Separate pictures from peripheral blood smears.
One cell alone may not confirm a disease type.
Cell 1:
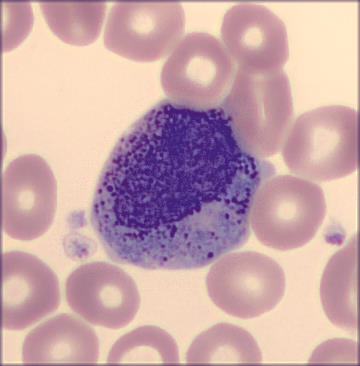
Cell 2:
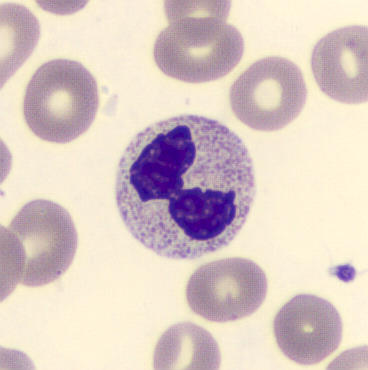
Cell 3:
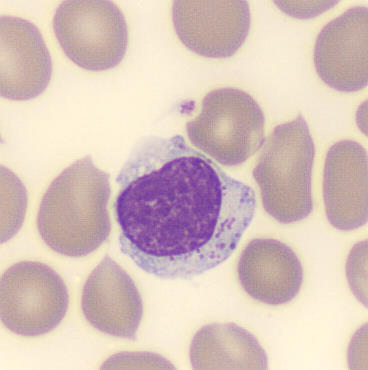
Cell 1: promyelocyte
Cell 2: neutrophil
Cell 3: large granular lymphocyte